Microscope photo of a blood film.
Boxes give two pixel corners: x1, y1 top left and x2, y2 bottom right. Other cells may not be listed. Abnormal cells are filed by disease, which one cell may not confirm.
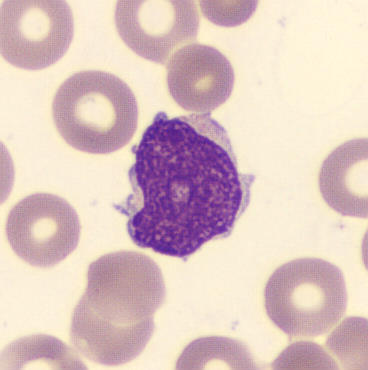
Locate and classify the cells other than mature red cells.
Undifferentiated blast: x1=125 y1=108 x2=251 y2=260